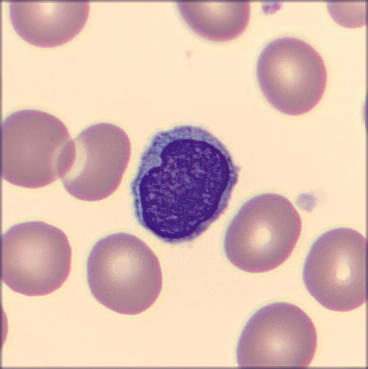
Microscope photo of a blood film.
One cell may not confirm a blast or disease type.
The cell is a lymphocyte.